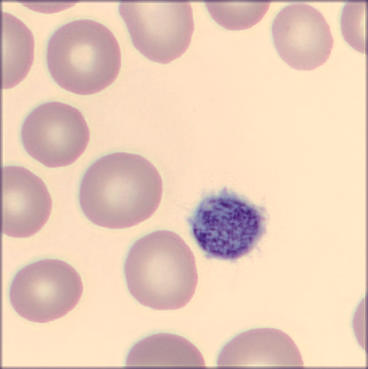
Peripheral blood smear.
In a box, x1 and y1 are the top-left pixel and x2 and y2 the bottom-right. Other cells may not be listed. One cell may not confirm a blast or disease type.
x1=188 y1=191 x2=266 y2=259: giant platelet